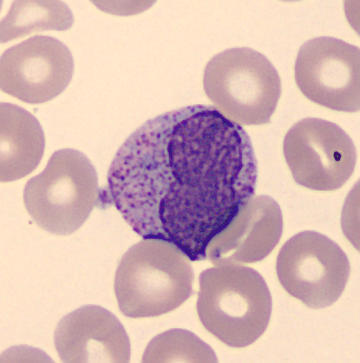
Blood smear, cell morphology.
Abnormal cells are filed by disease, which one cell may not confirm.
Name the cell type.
This is a metamyelocyte.